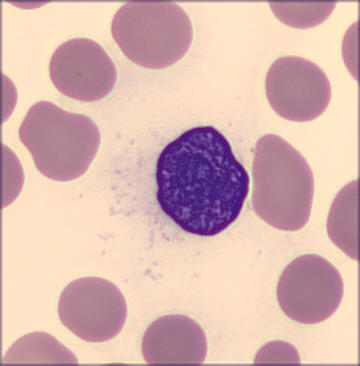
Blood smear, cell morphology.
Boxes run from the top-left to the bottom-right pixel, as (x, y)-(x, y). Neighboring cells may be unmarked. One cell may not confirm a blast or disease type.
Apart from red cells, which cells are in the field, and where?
Lysed cell: (152, 122)-(249, 238)